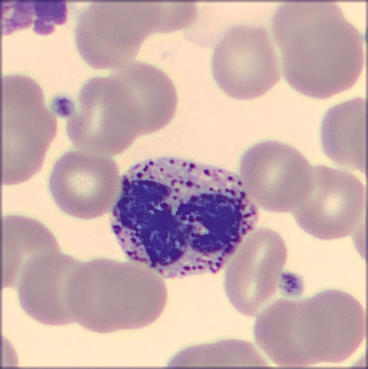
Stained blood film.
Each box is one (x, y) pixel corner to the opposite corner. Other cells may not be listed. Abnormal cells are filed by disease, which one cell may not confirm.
(103, 152) to (252, 277): basophil